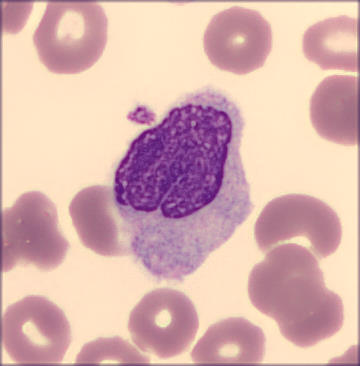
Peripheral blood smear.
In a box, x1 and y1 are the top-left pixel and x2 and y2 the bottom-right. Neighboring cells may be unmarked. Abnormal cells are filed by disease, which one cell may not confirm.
x1=111 y1=86 x2=252 y2=284: monocyte